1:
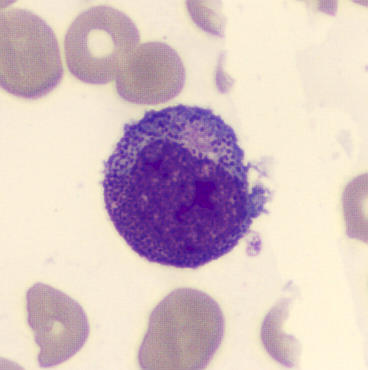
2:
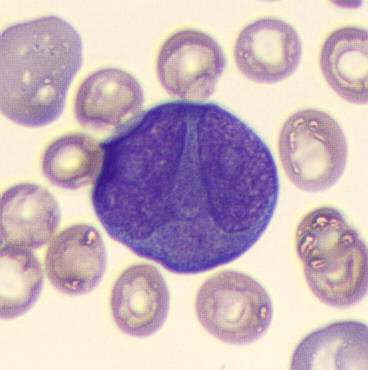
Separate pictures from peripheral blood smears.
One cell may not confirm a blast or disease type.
1: promyelocyte
2: acute promyelocytic leukemia (AML-M3) cell